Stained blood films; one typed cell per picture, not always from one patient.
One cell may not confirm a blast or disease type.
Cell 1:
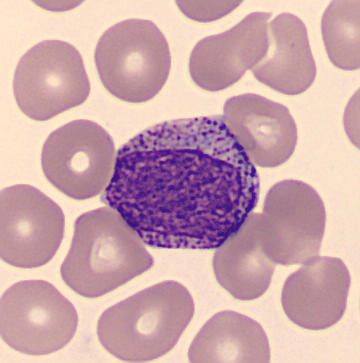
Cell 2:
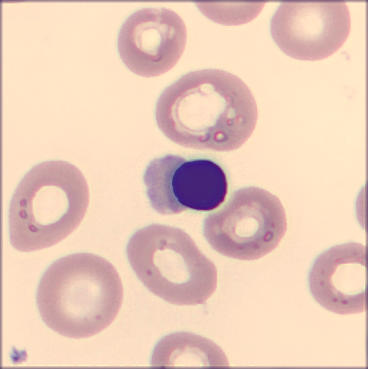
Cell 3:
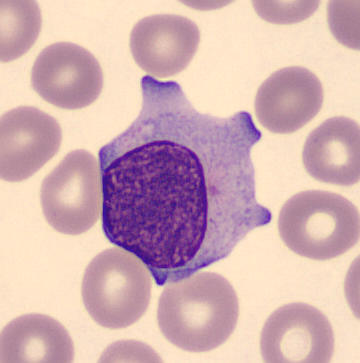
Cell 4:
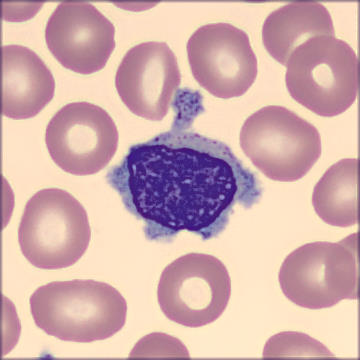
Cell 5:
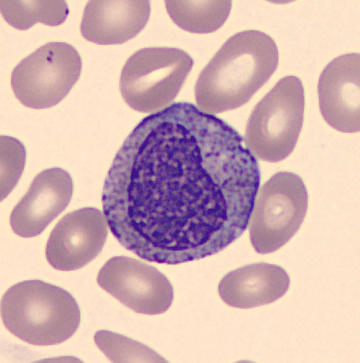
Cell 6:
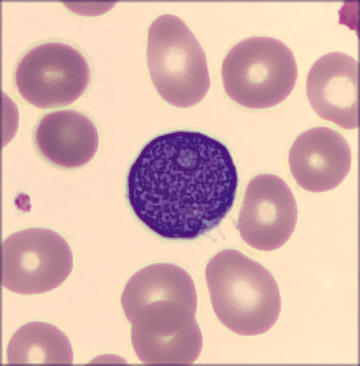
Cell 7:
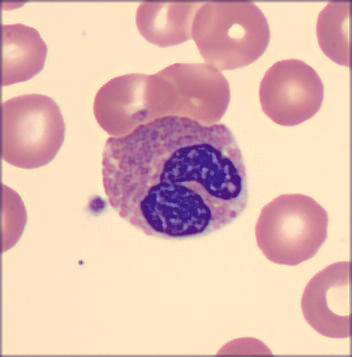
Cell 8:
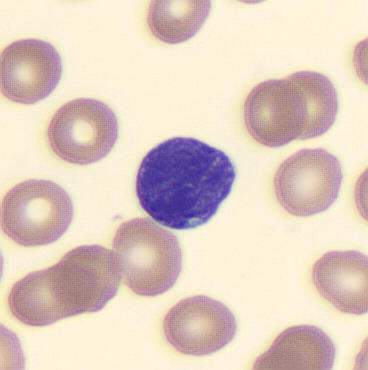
Cell 1: myelocyte
Cell 2: erythroblast
Cell 3: hyperbasophilic/activated lymphocyte
Cell 4: large granular lymphocyte
Cell 5: myelocyte
Cell 6: lymphoblast
Cell 7: eosinophil
Cell 8: lymphoblast